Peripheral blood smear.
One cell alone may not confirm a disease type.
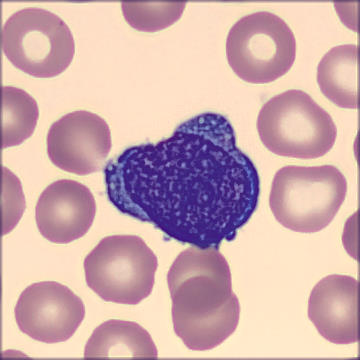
Lymphoblast.